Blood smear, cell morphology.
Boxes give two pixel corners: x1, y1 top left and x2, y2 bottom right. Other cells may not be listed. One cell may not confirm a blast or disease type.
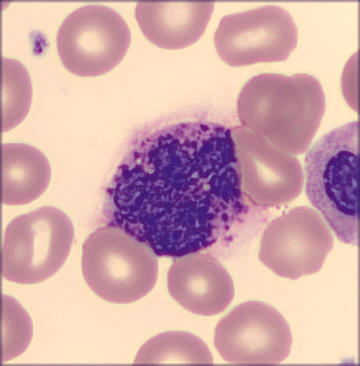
x1=99 y1=100 x2=262 y2=261: basophil